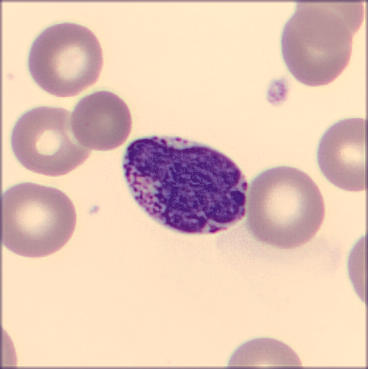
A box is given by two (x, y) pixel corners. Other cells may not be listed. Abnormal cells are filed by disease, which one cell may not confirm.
Blood smear, cell morphology.
Basophil: (122, 131)-(246, 236)